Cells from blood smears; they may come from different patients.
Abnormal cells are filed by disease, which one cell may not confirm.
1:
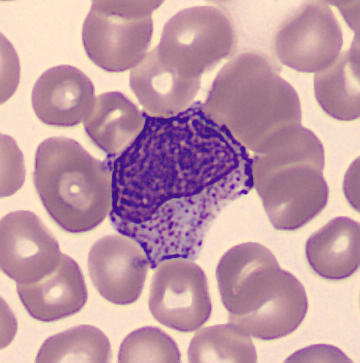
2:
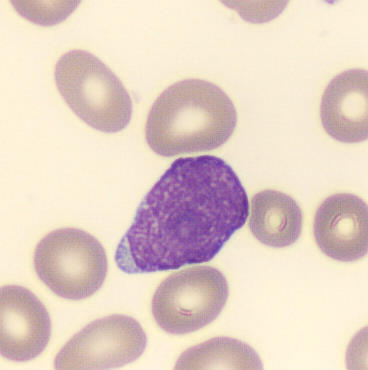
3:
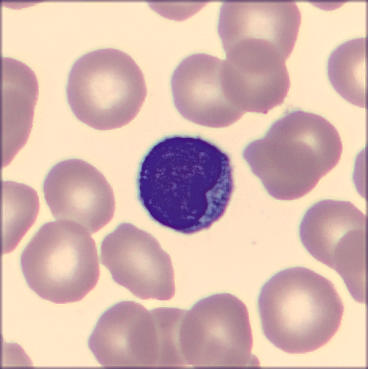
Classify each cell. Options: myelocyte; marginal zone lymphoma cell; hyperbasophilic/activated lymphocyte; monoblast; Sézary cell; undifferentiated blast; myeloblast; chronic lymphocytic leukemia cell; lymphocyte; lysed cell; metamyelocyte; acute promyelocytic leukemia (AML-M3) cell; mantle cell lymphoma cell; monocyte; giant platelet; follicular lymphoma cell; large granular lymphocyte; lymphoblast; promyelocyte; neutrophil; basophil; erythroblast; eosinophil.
1: myelocyte
2: lymphoblast
3: lymphocyte